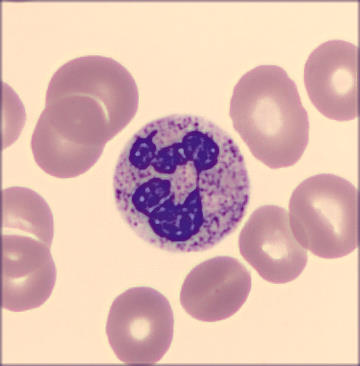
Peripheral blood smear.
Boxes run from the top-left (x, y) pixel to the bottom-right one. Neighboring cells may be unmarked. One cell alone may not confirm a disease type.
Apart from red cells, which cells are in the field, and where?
Neutrophil: (111, 112) to (251, 257)